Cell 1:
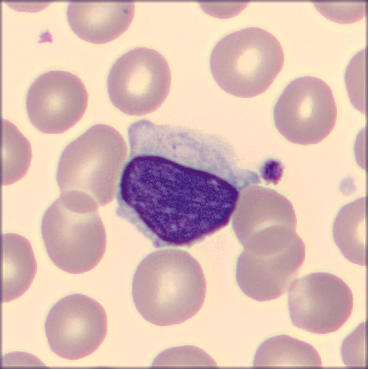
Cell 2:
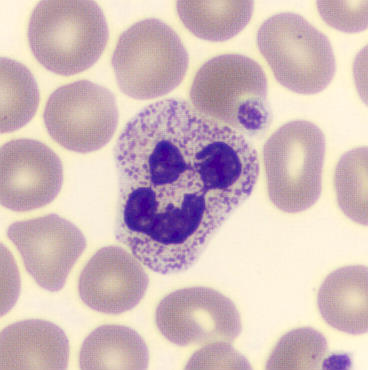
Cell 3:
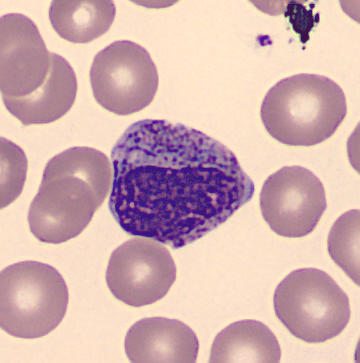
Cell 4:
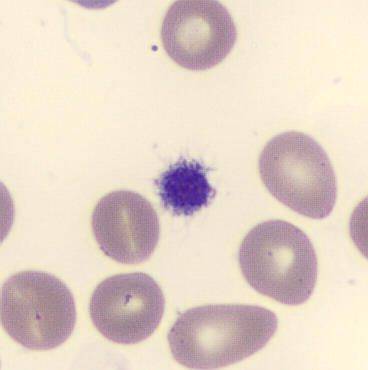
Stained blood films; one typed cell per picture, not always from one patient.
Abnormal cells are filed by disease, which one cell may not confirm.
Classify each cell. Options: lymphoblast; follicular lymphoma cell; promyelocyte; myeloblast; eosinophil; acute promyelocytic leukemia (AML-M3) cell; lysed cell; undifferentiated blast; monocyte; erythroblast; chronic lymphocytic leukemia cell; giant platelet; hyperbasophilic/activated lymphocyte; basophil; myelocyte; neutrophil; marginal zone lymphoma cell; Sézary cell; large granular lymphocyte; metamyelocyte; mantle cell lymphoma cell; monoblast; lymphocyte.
Cell 1: large granular lymphocyte
Cell 2: neutrophil
Cell 3: myelocyte
Cell 4: giant platelet